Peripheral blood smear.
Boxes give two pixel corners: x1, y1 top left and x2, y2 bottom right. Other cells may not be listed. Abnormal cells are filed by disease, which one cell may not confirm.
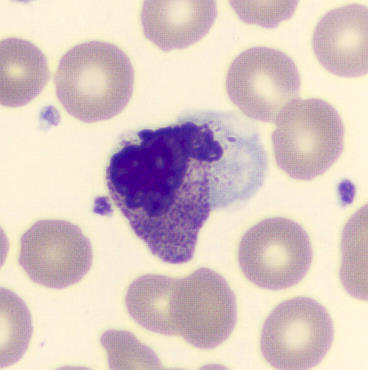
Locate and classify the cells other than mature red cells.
Neutrophil: x1=102 y1=108 x2=266 y2=266